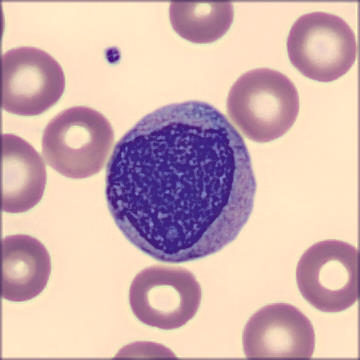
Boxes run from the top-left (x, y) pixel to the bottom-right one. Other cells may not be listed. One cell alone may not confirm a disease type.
Peripheral blood smear.
Acute promyelocytic leukemia (AML-M3) cell: (103, 99) to (257, 264)